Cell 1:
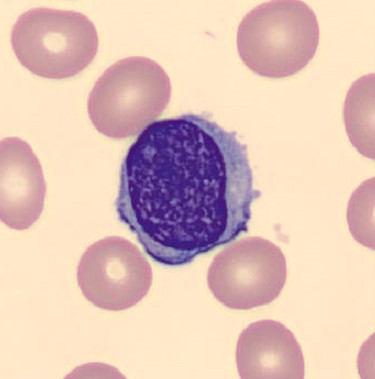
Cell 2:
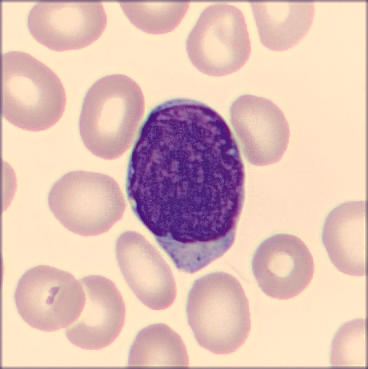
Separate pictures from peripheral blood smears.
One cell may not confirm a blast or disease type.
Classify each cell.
Cell 1: mantle cell lymphoma cell
Cell 2: Sézary cell